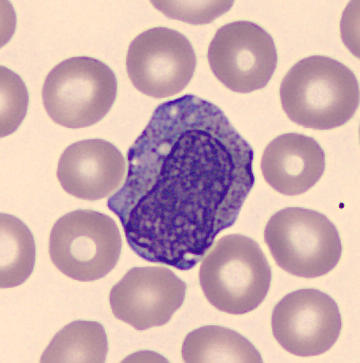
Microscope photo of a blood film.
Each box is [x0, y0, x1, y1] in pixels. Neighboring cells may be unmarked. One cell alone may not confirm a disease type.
[107, 94, 255, 271]: promyelocyte